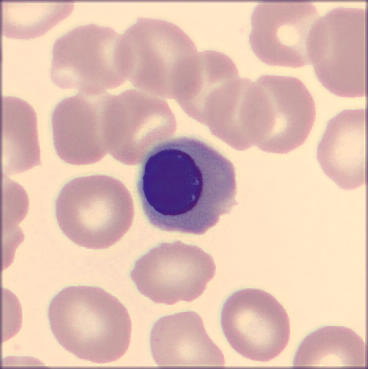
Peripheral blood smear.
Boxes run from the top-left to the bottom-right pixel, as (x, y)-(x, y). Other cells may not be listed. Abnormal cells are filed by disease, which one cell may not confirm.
Erythroblast: (137, 134)-(236, 235)